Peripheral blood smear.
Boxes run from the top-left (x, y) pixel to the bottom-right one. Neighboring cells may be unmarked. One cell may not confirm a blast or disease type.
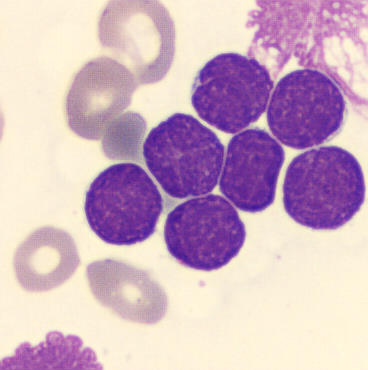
4 cells are marked: follicular lymphoma cell (4).
(82, 161) to (163, 246): follicular lymphoma cell
(163, 180) to (236, 284): follicular lymphoma cell
(189, 51) to (269, 133): follicular lymphoma cell
(280, 144) to (366, 231): follicular lymphoma cell